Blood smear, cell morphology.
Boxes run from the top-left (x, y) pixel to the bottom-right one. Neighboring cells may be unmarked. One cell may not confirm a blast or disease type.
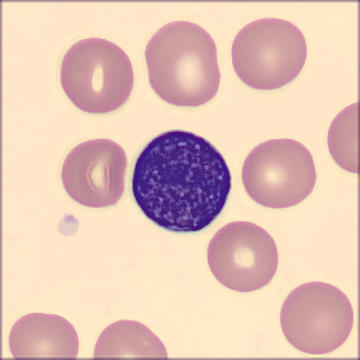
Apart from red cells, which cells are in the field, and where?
Undifferentiated blast: (130, 128) to (232, 235)